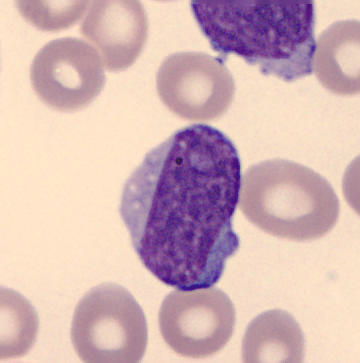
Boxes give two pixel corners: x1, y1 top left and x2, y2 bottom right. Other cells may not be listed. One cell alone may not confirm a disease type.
Microscope photo of a blood film.
Lymphoblast: x1=118 y1=122 x2=245 y2=290